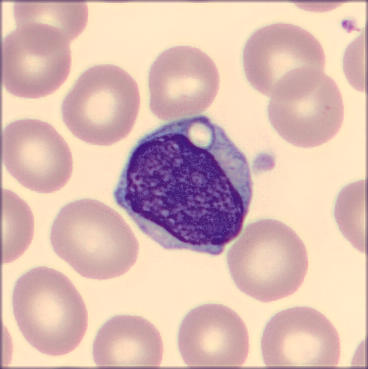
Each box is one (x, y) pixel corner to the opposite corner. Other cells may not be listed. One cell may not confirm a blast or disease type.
Peripheral blood smear.
Chronic lymphocytic leukemia cell: (111, 115) to (253, 258)